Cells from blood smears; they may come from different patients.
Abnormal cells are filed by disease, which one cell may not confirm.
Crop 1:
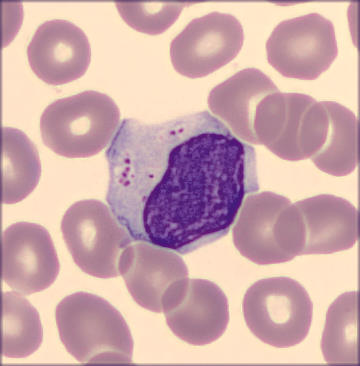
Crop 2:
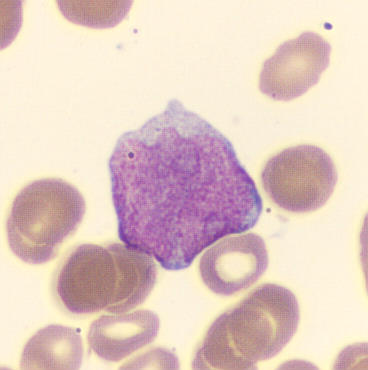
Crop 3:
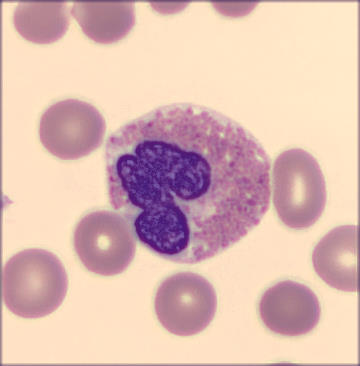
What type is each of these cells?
Crop 1: large granular lymphocyte
Crop 2: acute promyelocytic leukemia (AML-M3) cell
Crop 3: eosinophil